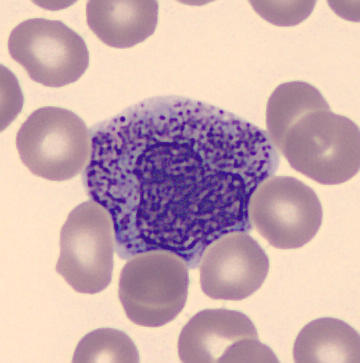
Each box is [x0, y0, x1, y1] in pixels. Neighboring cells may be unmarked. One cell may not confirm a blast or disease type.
Peripheral blood smear.
Promyelocyte: [82, 92, 273, 270]